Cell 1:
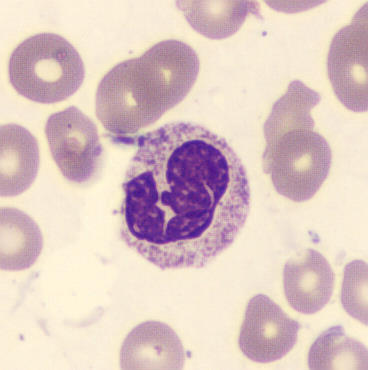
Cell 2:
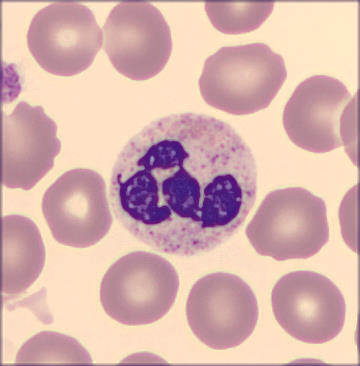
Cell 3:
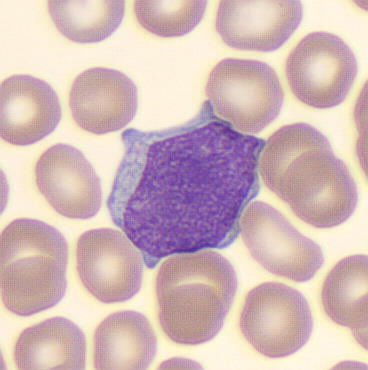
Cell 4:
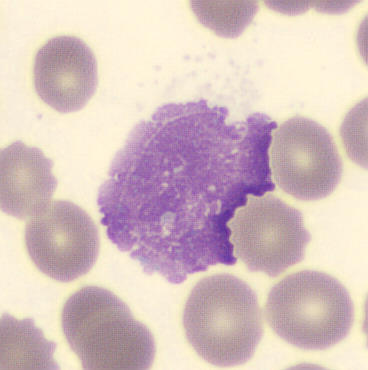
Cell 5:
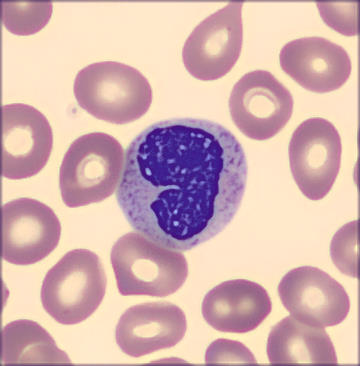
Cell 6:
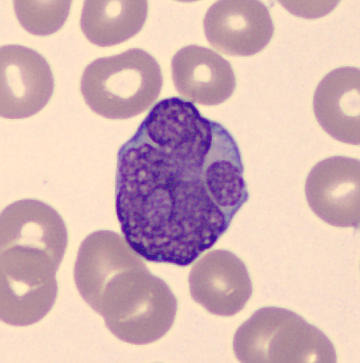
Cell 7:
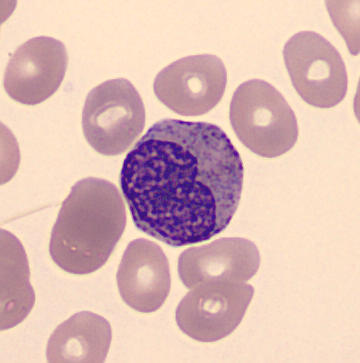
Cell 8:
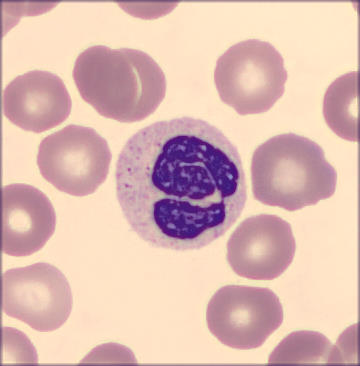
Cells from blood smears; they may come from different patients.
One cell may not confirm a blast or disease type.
Cell 1: neutrophil
Cell 2: neutrophil
Cell 3: mantle cell lymphoma cell
Cell 4: lysed cell
Cell 5: neutrophil
Cell 6: myeloblast
Cell 7: metamyelocyte
Cell 8: neutrophil